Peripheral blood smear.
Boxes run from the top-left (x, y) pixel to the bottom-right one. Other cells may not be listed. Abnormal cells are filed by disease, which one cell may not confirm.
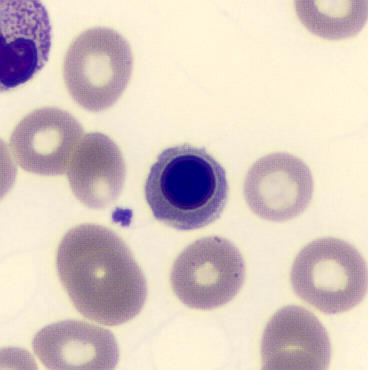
Erythroblast: (142, 141) to (231, 230)